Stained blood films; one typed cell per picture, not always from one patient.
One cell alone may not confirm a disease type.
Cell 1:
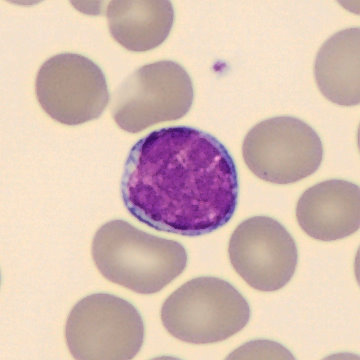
Chronic lymphocytic leukemia cell.
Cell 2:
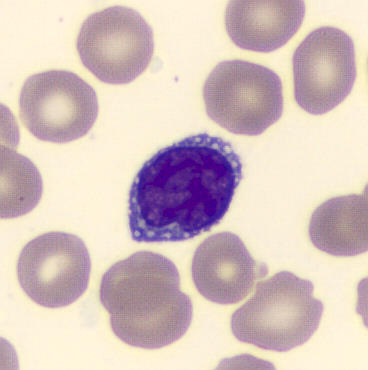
Lymphocyte.
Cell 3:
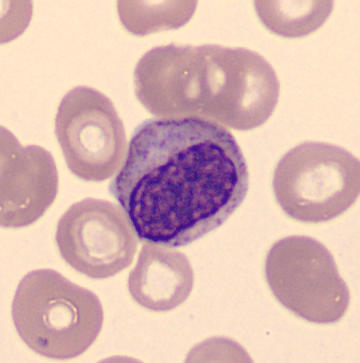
Metamyelocyte.
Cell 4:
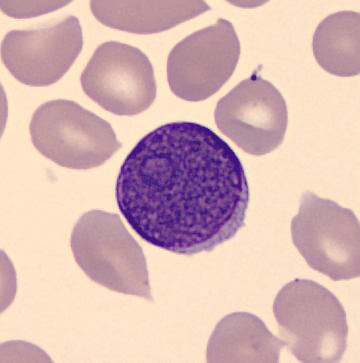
Myeloblast.
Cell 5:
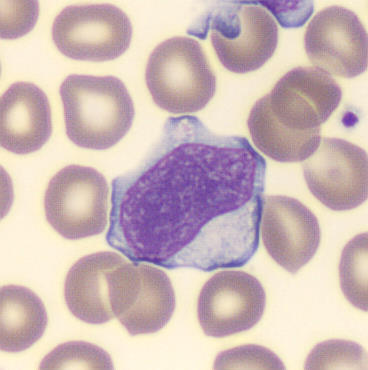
Hyperbasophilic/activated lymphocyte.
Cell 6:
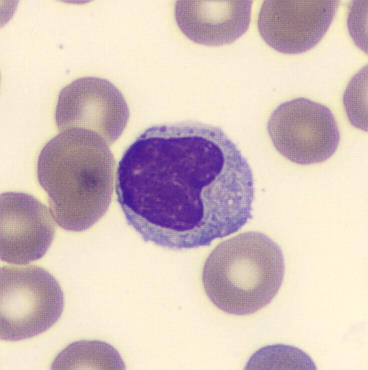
Lymphocyte.